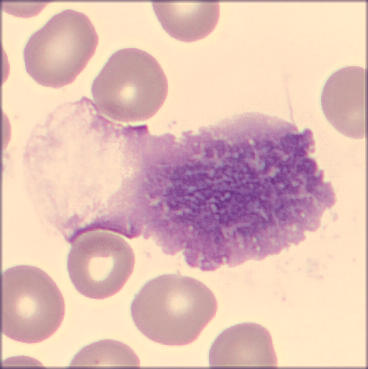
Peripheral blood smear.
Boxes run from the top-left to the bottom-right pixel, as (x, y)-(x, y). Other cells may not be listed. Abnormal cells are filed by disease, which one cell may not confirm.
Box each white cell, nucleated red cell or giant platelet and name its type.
Lysed cell: (144, 114)-(330, 269)